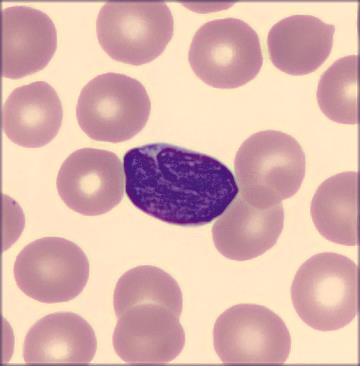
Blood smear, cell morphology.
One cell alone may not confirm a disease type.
The cell is a follicular lymphoma cell.